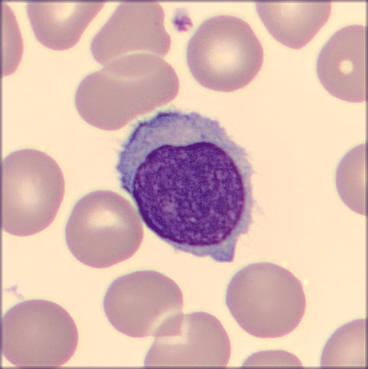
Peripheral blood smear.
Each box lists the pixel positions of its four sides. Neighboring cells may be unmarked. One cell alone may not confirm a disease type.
Marginal zone lymphoma cell: left=117, top=108, right=255, bottom=263